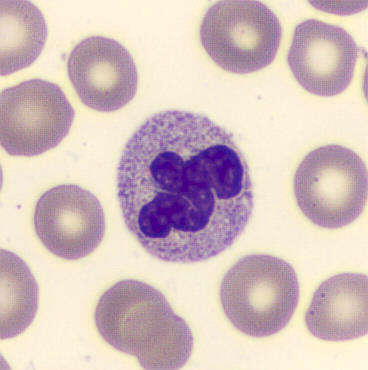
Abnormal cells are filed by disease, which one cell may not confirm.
Peripheral blood smear.
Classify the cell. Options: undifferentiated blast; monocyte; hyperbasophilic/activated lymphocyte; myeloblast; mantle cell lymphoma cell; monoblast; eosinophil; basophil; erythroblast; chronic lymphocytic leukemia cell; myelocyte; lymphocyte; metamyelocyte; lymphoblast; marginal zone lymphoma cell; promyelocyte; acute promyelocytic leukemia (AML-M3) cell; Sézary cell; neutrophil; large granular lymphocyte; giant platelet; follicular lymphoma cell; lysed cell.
This is a neutrophil.